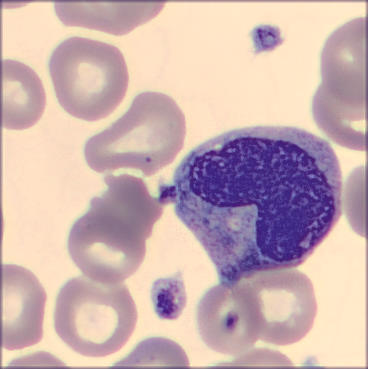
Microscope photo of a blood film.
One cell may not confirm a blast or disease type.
This is a monocyte.